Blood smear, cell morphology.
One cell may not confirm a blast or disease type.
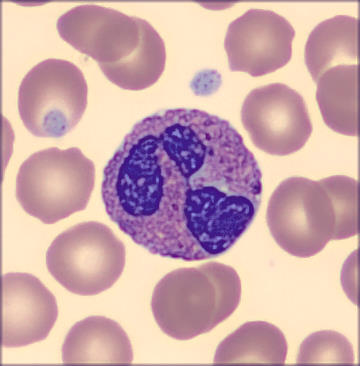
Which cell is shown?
Eosinophil.